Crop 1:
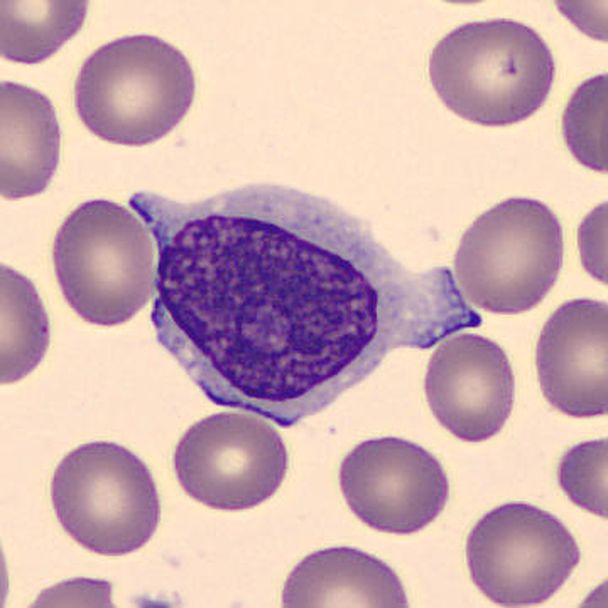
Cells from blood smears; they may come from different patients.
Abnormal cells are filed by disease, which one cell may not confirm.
Marginal zone lymphoma cell.
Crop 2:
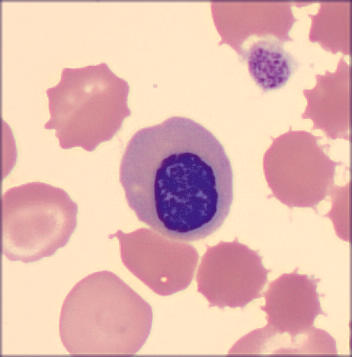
Erythroblast.
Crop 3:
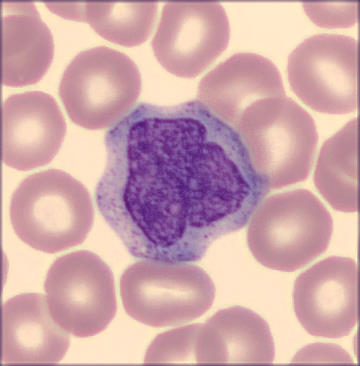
Monocyte.
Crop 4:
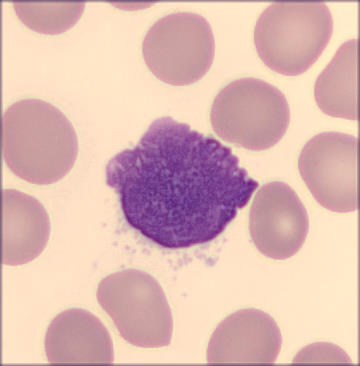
Lysed cell.